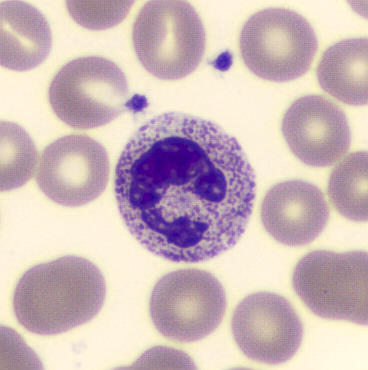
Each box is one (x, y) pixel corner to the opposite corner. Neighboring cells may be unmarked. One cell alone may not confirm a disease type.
Blood smear, cell morphology.
Neutrophil: (112, 110) to (259, 265)